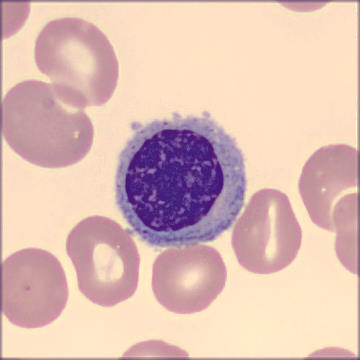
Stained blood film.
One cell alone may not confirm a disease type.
Large granular lymphocyte.